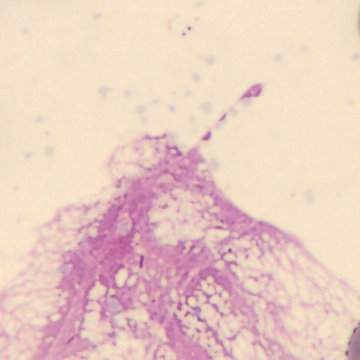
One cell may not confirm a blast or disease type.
Peripheral blood smear.
Cell type: lysed cell.